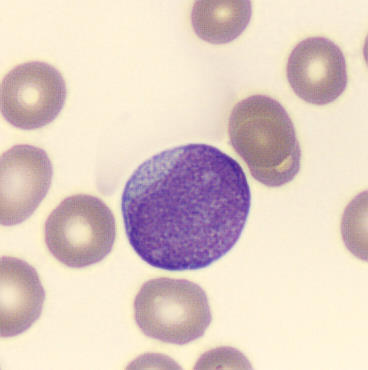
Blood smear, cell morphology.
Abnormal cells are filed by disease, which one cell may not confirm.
Undifferentiated blast.